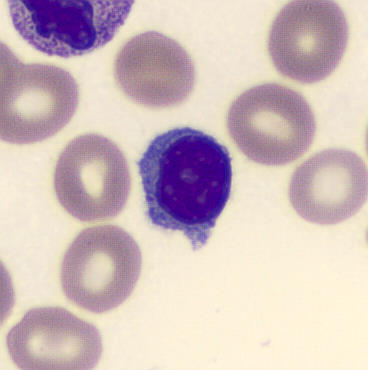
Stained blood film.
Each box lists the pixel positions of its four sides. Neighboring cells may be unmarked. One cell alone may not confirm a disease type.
Lymphocyte: left=136, top=122, right=235, bottom=249